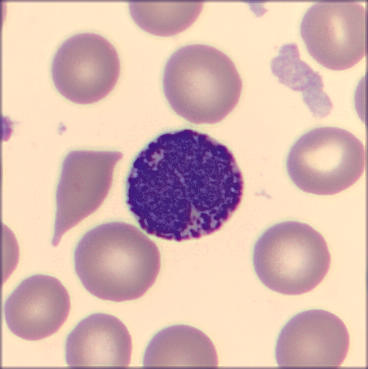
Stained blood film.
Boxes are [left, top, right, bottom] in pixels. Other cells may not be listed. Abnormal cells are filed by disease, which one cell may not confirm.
Basophil: [125, 126, 243, 244]